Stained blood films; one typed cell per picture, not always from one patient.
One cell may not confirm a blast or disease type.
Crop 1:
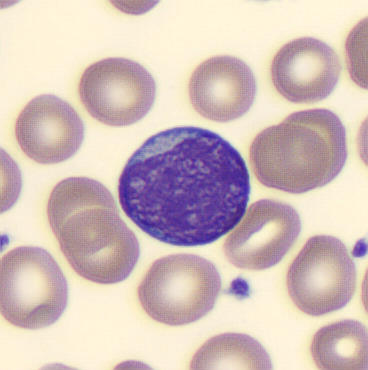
Lymphoblast.
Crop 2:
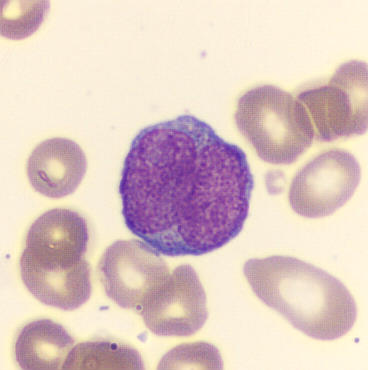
Acute promyelocytic leukemia (AML-M3) cell.
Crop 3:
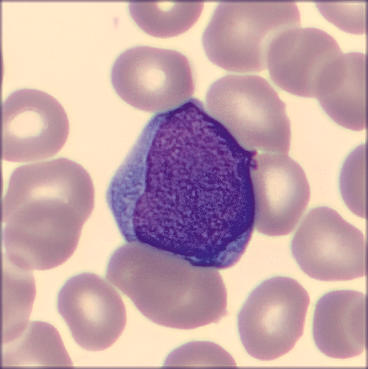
Myeloblast.